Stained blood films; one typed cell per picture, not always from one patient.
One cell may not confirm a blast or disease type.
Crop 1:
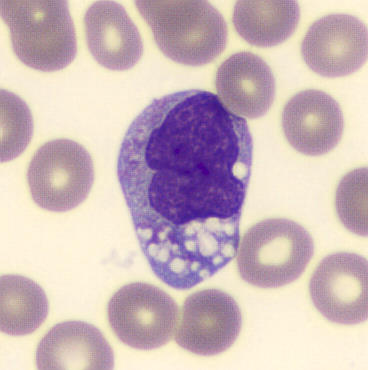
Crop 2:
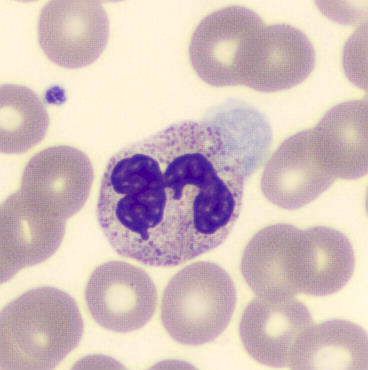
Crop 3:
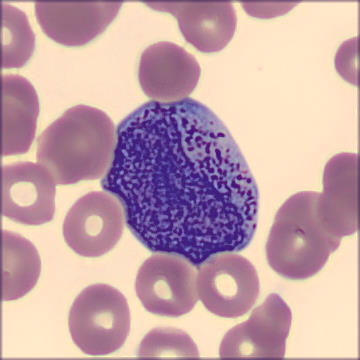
Crop 1: monocyte
Crop 2: neutrophil
Crop 3: acute promyelocytic leukemia (AML-M3) cell